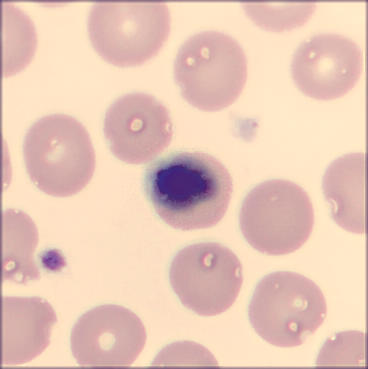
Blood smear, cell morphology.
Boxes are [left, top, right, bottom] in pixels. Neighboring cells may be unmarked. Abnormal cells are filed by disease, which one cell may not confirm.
Erythroblast: [145, 151, 234, 231]